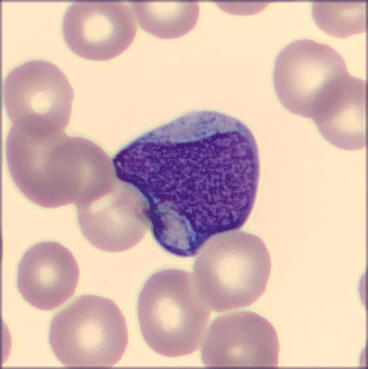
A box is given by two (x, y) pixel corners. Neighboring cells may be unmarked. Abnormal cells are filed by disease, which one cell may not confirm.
Microscope photo of a blood film.
Myeloblast: (112, 106)-(262, 256)